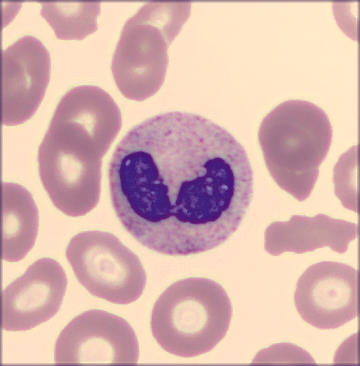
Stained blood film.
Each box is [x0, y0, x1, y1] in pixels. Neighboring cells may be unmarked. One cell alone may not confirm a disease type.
Neutrophil: [107, 109, 255, 258]